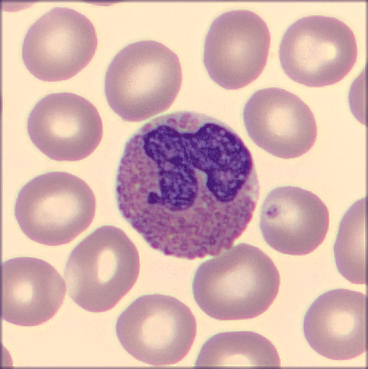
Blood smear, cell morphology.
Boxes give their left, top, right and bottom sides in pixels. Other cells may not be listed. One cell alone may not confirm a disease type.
Eosinophil: left=113, top=109, right=260, bottom=261